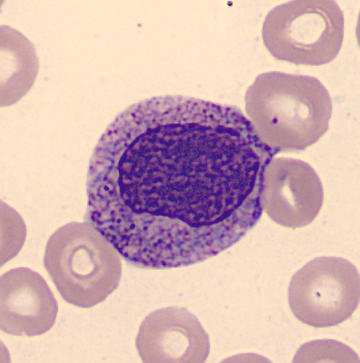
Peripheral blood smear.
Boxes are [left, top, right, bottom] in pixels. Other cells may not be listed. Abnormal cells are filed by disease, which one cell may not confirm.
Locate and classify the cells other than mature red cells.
Promyelocyte: [84, 89, 268, 273]